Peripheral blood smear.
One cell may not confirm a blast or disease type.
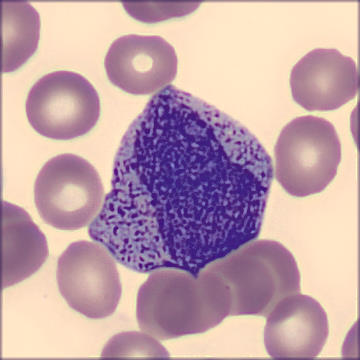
Cell type: acute promyelocytic leukemia (AML-M3) cell.